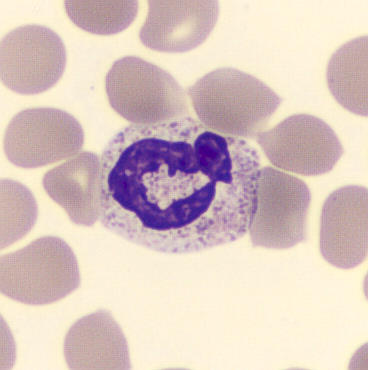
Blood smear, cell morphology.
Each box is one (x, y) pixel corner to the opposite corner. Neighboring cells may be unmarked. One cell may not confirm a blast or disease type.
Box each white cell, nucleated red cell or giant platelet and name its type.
Neutrophil: (97, 111) to (261, 258)